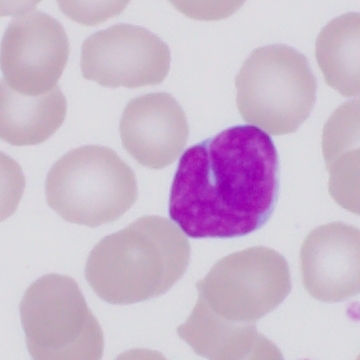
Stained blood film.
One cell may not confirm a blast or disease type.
Cell type: follicular lymphoma cell.